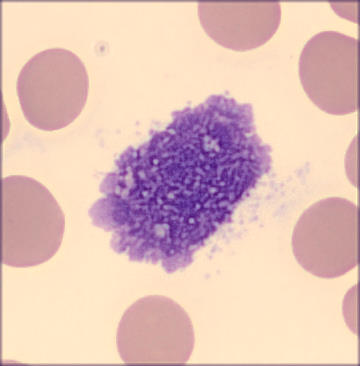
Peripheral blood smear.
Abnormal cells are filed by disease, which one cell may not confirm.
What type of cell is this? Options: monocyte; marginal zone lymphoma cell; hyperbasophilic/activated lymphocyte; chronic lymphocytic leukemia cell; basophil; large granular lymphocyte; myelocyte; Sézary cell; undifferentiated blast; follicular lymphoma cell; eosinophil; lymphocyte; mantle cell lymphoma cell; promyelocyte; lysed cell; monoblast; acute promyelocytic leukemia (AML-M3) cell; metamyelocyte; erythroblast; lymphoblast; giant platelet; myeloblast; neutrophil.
Lysed cell.